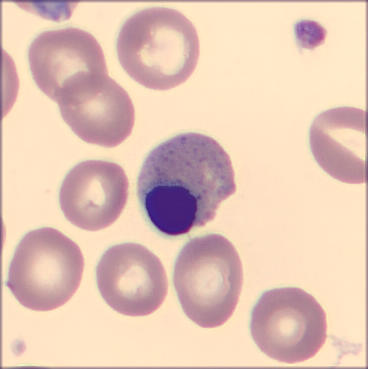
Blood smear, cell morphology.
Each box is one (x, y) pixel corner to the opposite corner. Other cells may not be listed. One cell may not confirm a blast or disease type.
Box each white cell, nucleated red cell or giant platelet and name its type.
Erythroblast: (135, 130) to (235, 236)